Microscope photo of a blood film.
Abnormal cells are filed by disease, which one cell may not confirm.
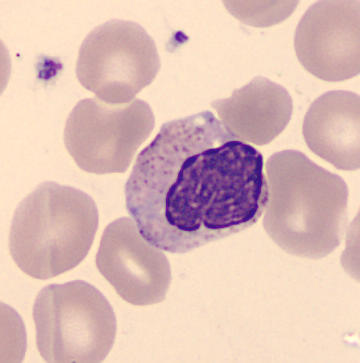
The cell is a metamyelocyte.